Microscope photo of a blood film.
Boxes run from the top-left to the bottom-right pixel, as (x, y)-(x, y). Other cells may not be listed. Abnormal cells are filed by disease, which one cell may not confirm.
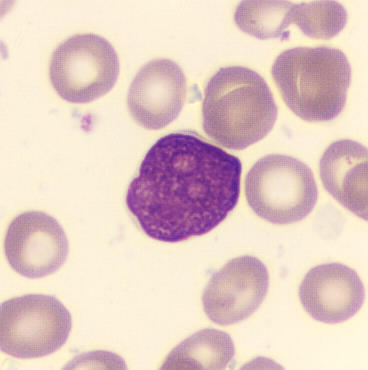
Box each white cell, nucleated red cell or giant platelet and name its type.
Lymphoblast: (126, 129)-(243, 245)